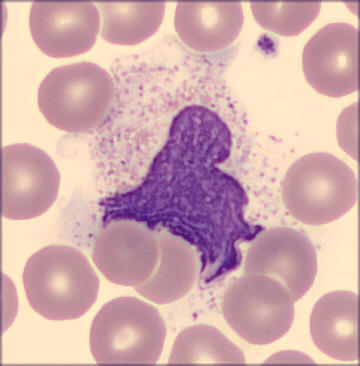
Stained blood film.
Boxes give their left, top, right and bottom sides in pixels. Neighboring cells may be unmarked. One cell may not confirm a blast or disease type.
left=95, top=39, right=255, bottom=286: lysed cell